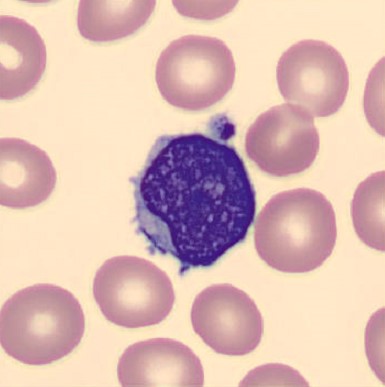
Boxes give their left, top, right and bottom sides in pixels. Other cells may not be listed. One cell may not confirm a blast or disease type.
Stained blood film.
Mantle cell lymphoma cell: left=130, top=128, right=257, bottom=271